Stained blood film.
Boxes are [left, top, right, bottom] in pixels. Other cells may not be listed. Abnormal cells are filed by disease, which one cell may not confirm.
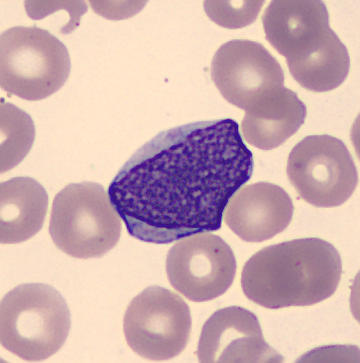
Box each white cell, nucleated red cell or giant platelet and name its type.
Myeloblast: [107, 116, 252, 246]